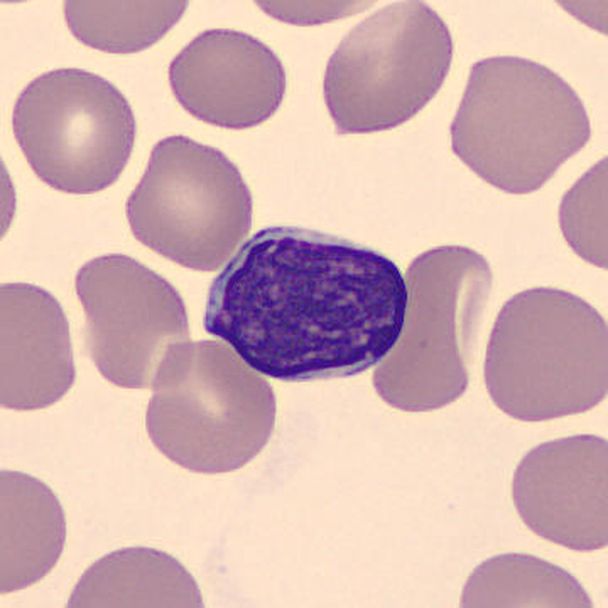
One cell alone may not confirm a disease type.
Stained blood film.
The cell is a chronic lymphocytic leukemia cell.